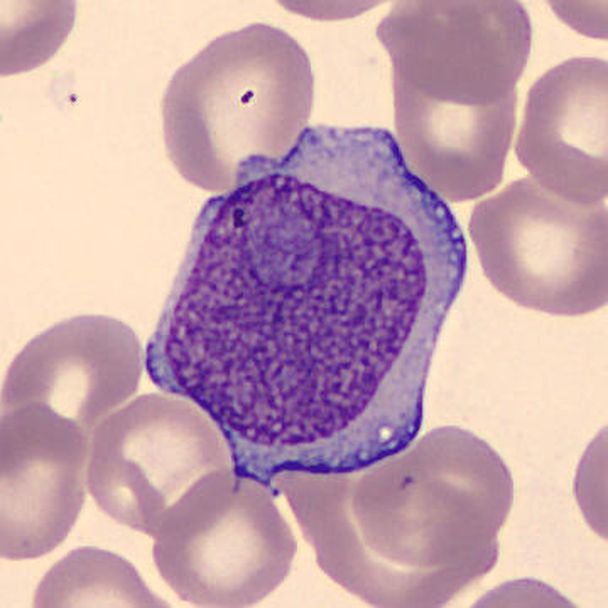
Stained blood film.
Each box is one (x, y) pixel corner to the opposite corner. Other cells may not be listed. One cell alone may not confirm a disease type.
Myeloblast: (145, 117) to (470, 482)